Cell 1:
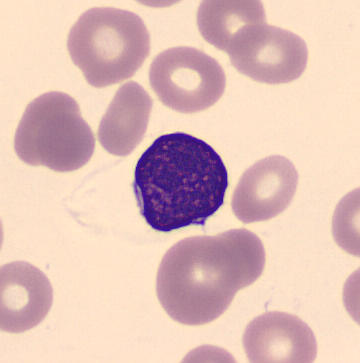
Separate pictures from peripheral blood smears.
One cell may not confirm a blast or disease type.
Lymphocyte.
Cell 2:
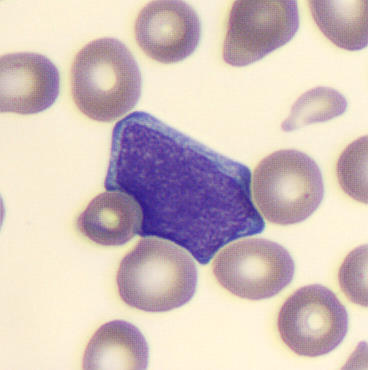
Undifferentiated blast.